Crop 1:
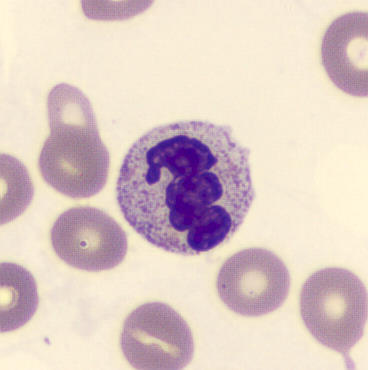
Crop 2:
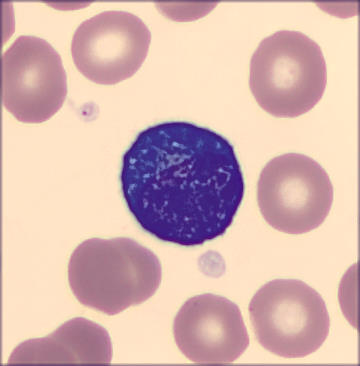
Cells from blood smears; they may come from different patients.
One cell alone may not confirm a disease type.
Crop 1: neutrophil
Crop 2: hyperbasophilic/activated lymphocyte